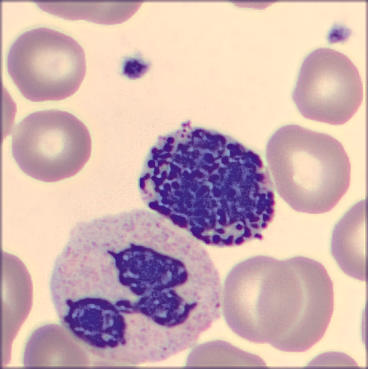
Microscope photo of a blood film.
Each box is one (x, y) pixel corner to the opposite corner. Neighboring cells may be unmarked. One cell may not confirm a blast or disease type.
(47, 209) to (222, 367): neutrophil
(136, 122) to (276, 250): basophil